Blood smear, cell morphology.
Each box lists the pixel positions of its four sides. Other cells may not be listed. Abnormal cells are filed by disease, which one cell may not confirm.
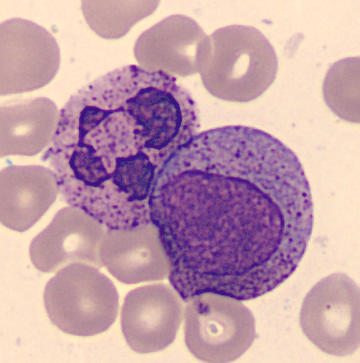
left=148, top=124, right=315, bottom=303: promyelocyte